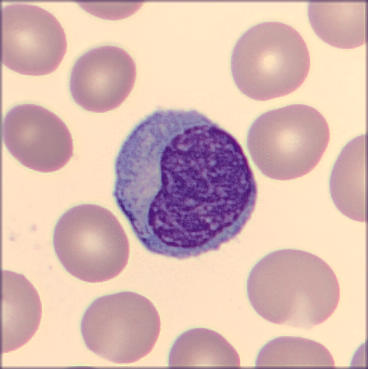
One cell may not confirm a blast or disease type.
Blood smear, cell morphology.
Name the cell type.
The cell is a hyperbasophilic/activated lymphocyte.